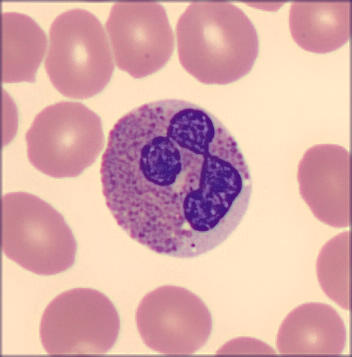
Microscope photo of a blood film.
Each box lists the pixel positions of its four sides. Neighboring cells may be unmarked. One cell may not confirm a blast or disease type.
Eosinophil: left=99, top=95, right=251, bottom=260